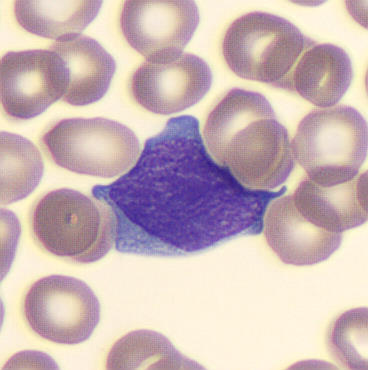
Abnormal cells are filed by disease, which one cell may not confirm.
Stained blood film.
Classified as a mantle cell lymphoma cell.